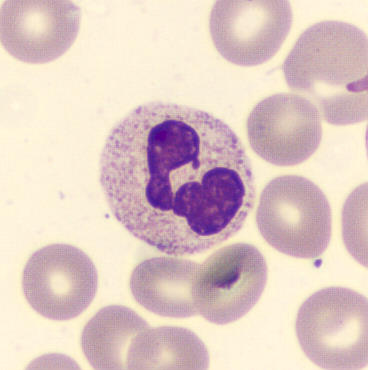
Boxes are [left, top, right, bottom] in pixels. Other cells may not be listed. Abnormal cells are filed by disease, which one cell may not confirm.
Stained blood film.
[97, 99, 256, 257]: neutrophil